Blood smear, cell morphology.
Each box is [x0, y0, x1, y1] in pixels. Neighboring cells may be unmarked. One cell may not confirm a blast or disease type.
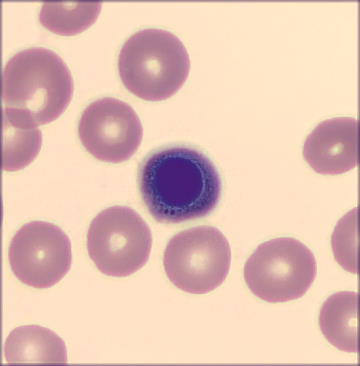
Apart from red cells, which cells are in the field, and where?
Erythroblast: [136, 144, 223, 223]